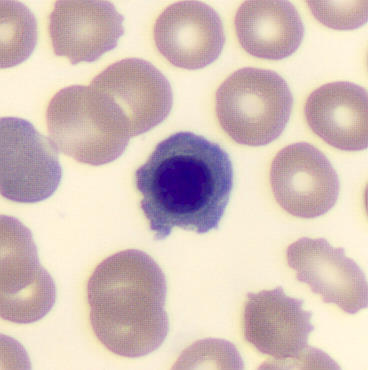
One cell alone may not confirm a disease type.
Stained blood film.
This is an erythroblast.